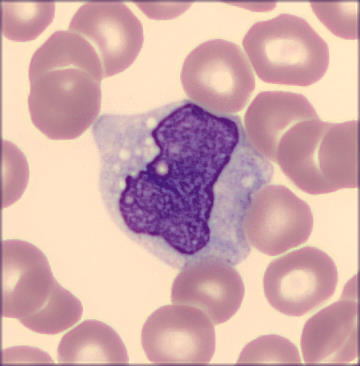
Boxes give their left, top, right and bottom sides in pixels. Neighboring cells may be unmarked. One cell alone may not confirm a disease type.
Stained blood film.
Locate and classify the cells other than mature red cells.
Monocyte: left=93, top=98, right=271, bottom=272